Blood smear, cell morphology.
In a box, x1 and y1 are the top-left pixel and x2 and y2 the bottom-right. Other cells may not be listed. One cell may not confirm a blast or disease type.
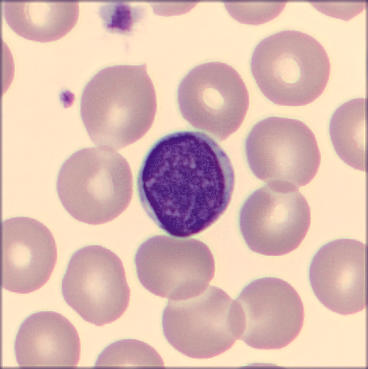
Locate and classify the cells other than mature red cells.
Chronic lymphocytic leukemia cell: x1=137 y1=128 x2=234 y2=236